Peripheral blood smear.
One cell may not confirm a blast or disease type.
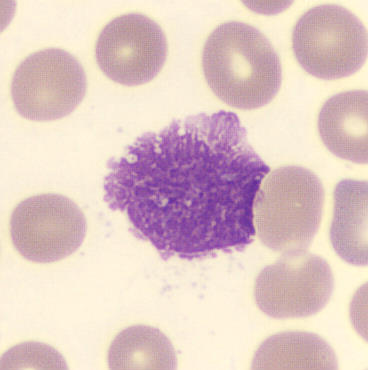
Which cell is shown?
This is a lysed cell.